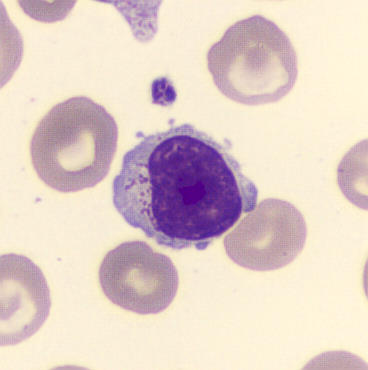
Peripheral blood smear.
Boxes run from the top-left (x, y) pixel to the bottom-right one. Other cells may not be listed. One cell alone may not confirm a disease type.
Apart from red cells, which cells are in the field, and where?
Large granular lymphocyte: (110, 123) to (256, 253)